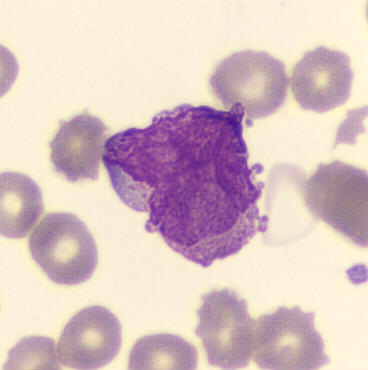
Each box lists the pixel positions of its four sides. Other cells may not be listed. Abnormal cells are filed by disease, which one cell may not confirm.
Blood smear, cell morphology.
left=100, top=101, right=264, bottom=270: acute promyelocytic leukemia (AML-M3) cell